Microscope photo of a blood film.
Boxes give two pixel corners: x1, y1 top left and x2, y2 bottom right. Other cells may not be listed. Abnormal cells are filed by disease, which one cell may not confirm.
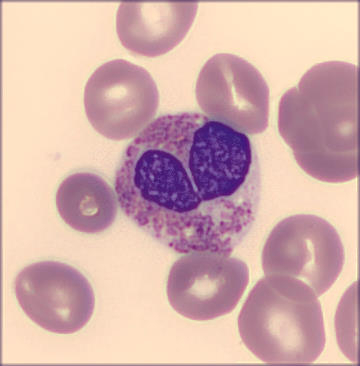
x1=112 y1=109 x2=264 y2=257: eosinophil